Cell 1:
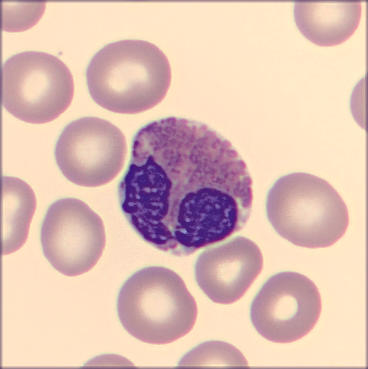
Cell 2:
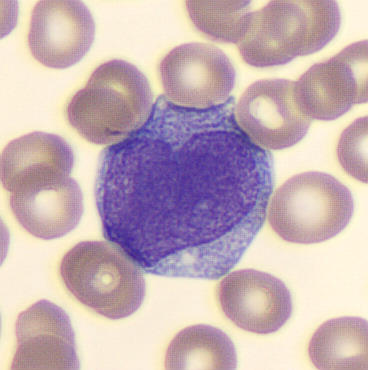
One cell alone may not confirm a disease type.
Stained blood films; one typed cell per picture, not always from one patient.
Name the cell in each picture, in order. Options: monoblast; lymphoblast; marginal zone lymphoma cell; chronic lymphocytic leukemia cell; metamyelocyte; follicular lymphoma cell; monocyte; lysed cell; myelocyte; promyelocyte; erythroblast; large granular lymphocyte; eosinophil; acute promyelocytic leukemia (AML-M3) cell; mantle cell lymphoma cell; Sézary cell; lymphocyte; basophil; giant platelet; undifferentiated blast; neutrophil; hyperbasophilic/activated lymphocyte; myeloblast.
Cell 1: eosinophil
Cell 2: monoblast